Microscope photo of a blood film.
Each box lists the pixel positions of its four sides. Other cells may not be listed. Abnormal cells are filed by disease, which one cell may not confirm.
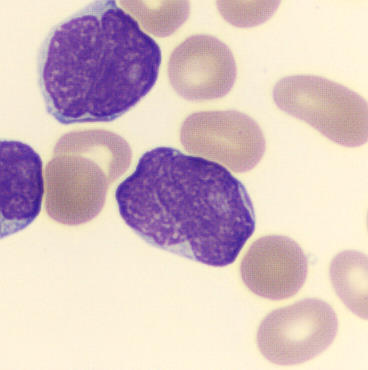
left=37, top=0, right=161, bottom=129: mantle cell lymphoma cell
left=115, top=143, right=258, bottom=269: mantle cell lymphoma cell